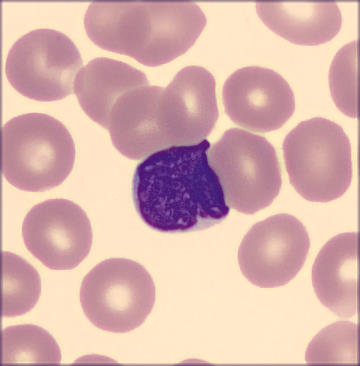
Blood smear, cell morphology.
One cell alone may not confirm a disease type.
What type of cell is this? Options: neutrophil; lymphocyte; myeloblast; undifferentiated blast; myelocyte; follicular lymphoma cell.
The cell is a follicular lymphoma cell.